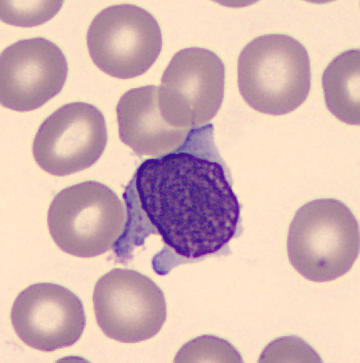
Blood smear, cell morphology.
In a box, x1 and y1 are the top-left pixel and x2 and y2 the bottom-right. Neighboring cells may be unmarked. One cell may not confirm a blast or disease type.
Hyperbasophilic/activated lymphocyte: x1=107 y1=113 x2=233 y2=260